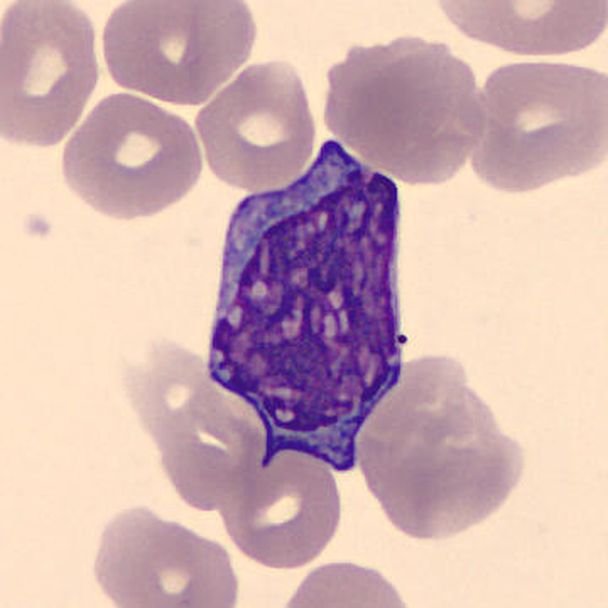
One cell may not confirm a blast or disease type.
Microscope photo of a blood film.
Cell type: lymphoblast.